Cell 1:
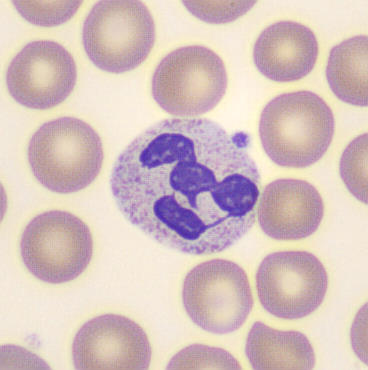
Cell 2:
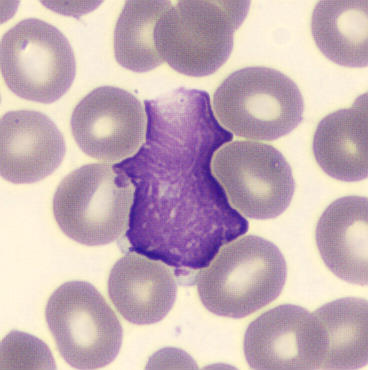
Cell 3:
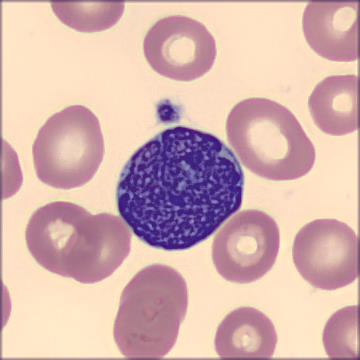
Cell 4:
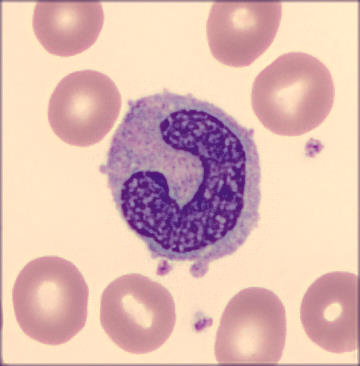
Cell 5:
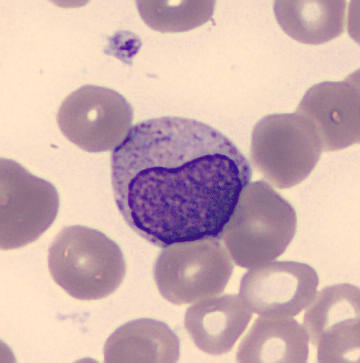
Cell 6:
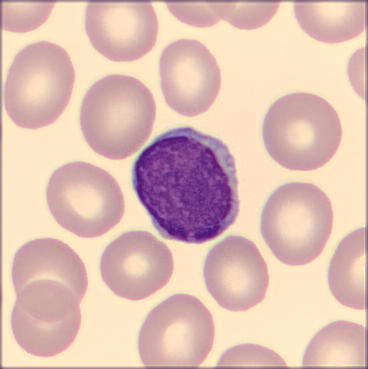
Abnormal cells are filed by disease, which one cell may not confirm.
Cells from blood smears; they may come from different patients.
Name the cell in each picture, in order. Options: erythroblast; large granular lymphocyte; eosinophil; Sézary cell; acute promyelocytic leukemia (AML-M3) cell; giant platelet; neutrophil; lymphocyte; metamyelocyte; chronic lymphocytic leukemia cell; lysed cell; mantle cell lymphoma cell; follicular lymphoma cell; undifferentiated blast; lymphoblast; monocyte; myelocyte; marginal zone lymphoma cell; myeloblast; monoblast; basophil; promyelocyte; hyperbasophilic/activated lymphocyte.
Cell 1: neutrophil
Cell 2: lysed cell
Cell 3: undifferentiated blast
Cell 4: monocyte
Cell 5: myelocyte
Cell 6: lymphocyte